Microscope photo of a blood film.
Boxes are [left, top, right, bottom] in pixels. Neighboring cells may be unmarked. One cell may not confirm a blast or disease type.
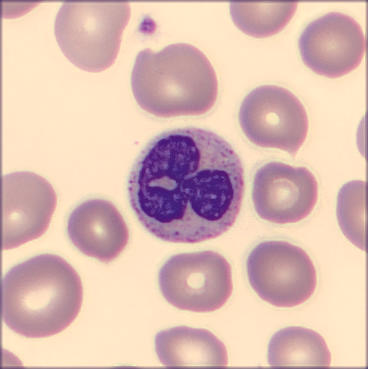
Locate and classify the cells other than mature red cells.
Neutrophil: [126, 124, 245, 244]